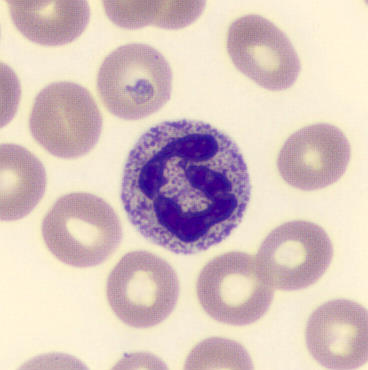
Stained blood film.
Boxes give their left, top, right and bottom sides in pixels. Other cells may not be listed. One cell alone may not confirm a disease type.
left=117, top=116, right=255, bottom=259: neutrophil